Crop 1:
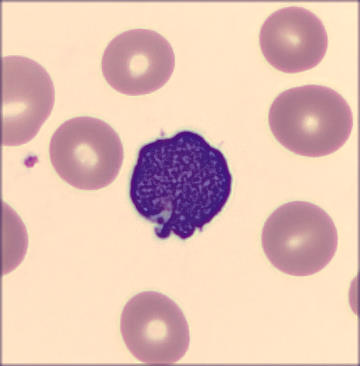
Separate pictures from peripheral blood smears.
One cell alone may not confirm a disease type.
Lymphoblast.
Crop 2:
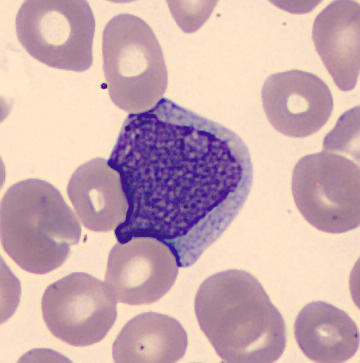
Myeloblast.